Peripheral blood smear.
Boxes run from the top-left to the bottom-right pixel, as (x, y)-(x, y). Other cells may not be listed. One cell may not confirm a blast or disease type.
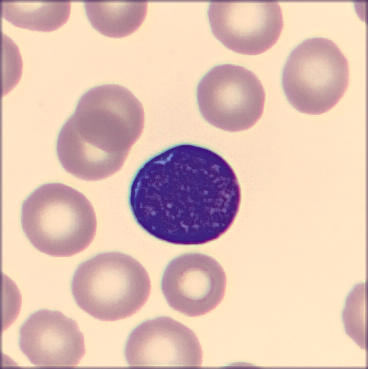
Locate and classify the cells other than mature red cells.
Lymphoblast: (127, 140)-(241, 246)